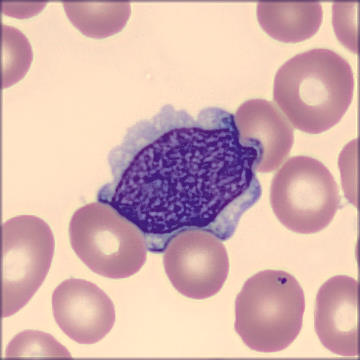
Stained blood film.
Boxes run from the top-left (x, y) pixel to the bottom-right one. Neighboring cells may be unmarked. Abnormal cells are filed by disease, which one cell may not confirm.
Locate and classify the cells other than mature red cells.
Undifferentiated blast: (98, 104) to (263, 251)